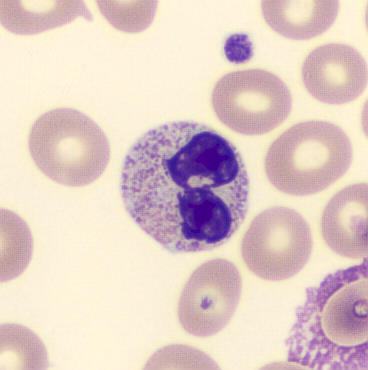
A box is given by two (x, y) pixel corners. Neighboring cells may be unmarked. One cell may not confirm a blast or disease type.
Blood smear, cell morphology.
Neutrophil: (117, 117)-(253, 257)